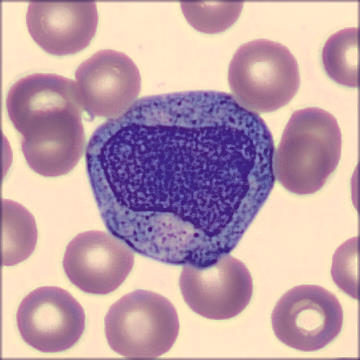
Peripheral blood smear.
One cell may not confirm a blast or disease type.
This is an acute promyelocytic leukemia (AML-M3) cell.